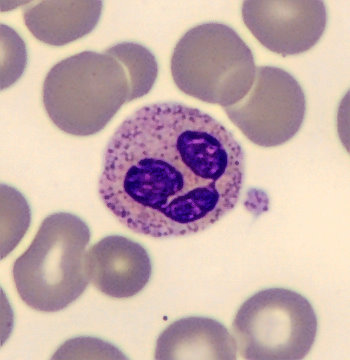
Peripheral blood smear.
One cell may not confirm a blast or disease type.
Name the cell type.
Neutrophil.